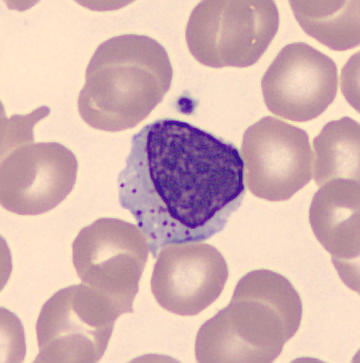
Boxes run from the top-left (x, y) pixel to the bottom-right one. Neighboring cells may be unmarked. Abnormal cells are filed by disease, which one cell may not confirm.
Stained blood film.
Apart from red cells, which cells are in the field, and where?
Large granular lymphocyte: (118, 116) to (245, 249)